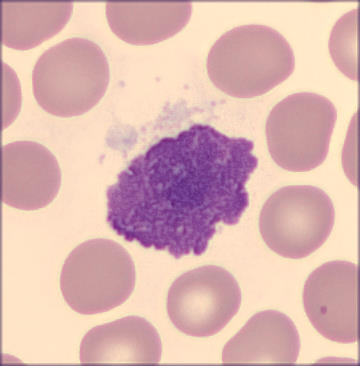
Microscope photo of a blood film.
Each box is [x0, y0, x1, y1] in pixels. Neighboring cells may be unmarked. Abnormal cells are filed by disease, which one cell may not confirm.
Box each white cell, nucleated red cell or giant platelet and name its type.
Lysed cell: [103, 122, 255, 258]